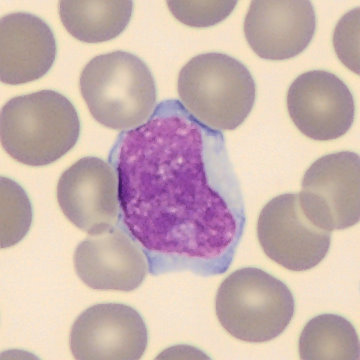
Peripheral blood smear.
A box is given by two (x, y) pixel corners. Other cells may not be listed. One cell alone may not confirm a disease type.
(105, 97)-(250, 282): hyperbasophilic/activated lymphocyte